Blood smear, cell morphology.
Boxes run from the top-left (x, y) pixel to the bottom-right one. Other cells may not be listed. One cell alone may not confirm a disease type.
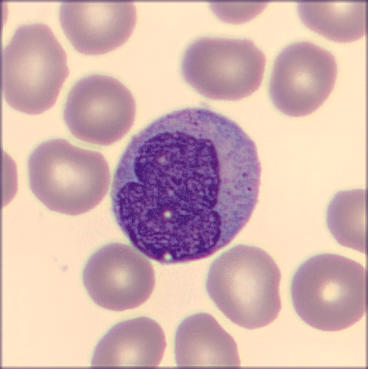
(110, 107) to (262, 265): monocyte